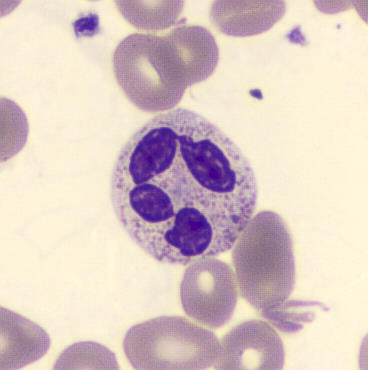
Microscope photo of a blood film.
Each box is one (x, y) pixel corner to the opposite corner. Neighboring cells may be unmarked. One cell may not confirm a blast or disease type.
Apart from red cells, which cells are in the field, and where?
Neutrophil: (107, 108) to (258, 267)